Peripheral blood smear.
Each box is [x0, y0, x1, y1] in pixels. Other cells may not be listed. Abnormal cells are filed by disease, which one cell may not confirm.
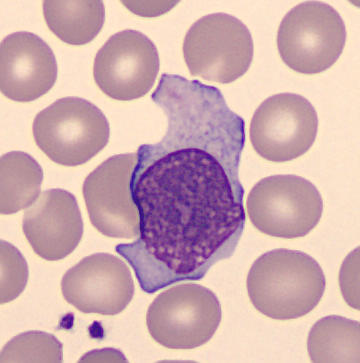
[123, 68, 246, 295]: hyperbasophilic/activated lymphocyte